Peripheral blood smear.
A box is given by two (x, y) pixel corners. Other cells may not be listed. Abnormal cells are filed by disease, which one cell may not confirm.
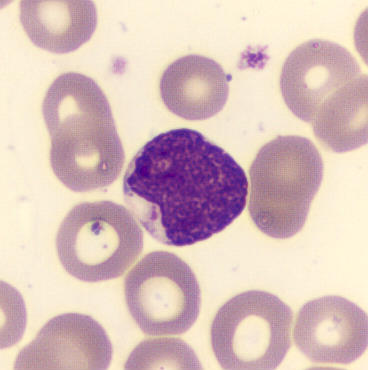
Myeloblast: (123, 125)-(249, 249)